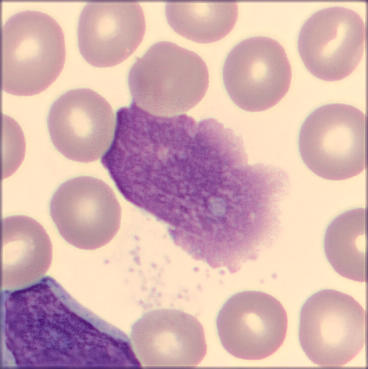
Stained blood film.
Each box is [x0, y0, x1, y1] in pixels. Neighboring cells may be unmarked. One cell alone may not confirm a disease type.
[98, 104, 278, 270]: lysed cell